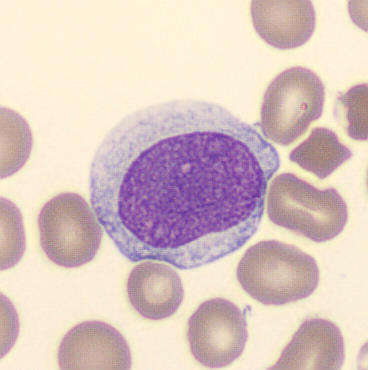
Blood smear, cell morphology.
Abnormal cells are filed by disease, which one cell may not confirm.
Cell type: monoblast.